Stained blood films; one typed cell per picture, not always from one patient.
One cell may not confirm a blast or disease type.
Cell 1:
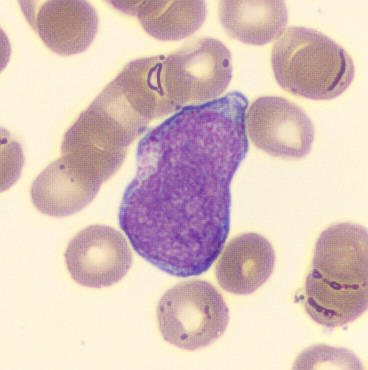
Acute promyelocytic leukemia (AML-M3) cell.
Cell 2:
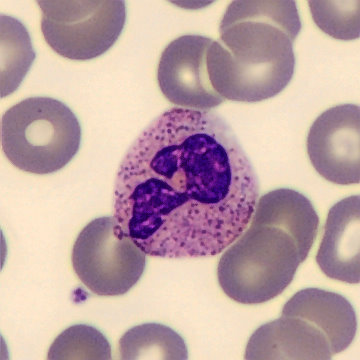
Neutrophil.
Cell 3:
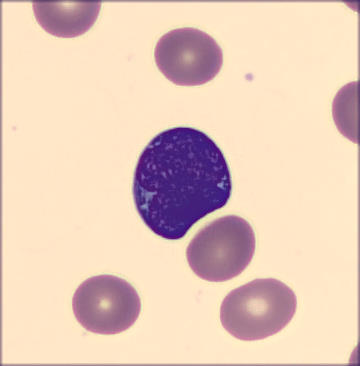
Follicular lymphoma cell.